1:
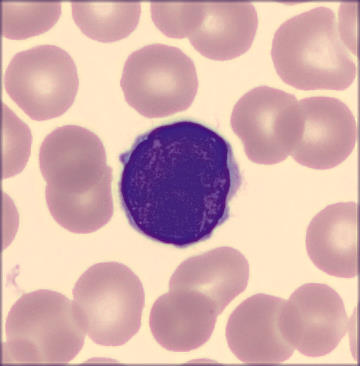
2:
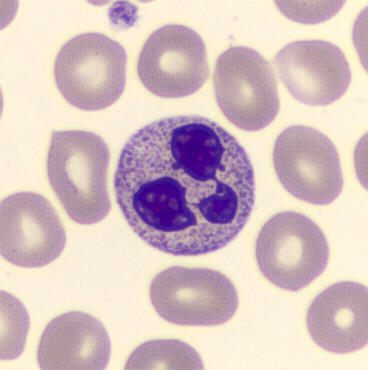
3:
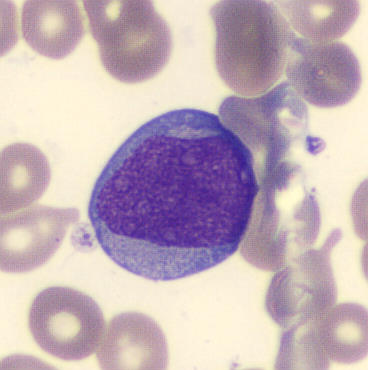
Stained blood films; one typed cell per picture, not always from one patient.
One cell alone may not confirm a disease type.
1: Sézary cell
2: neutrophil
3: myeloblast